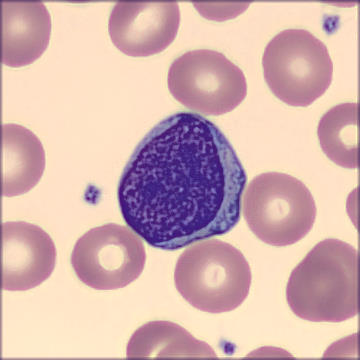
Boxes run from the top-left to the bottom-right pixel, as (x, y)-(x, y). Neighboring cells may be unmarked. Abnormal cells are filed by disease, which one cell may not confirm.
Blood smear, cell morphology.
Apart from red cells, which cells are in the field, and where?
Myeloblast: (116, 111)-(249, 253)